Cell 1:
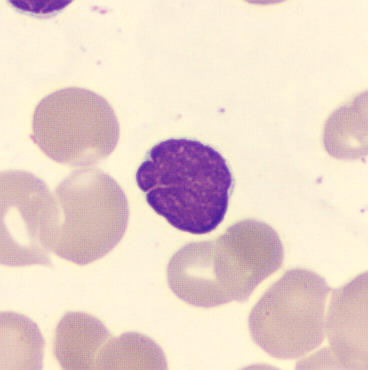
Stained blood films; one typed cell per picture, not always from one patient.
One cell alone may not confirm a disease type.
Follicular lymphoma cell.
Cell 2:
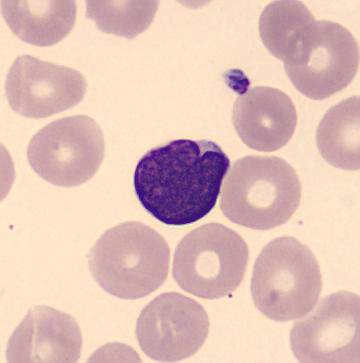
Follicular lymphoma cell.
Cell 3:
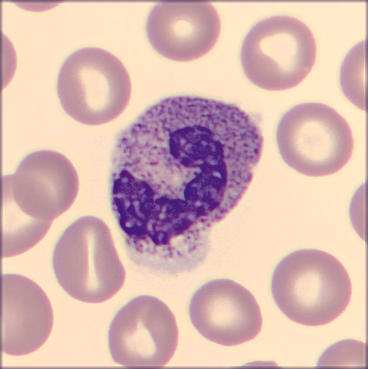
Neutrophil.
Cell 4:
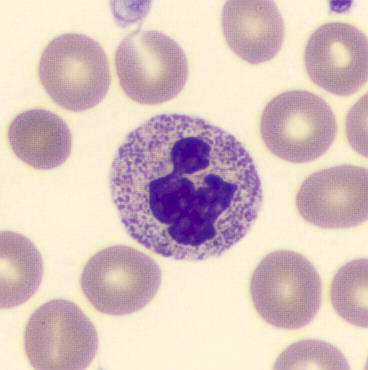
Neutrophil.